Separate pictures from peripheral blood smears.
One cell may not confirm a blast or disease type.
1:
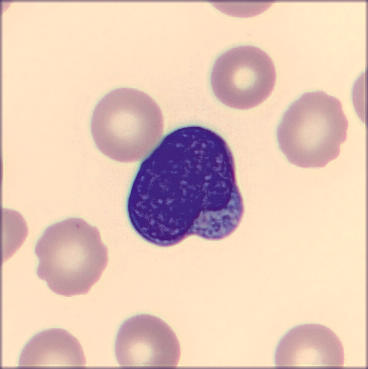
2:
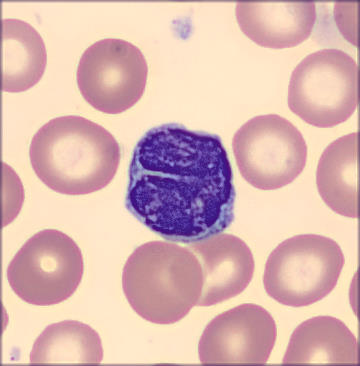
1: lymphoblast
2: follicular lymphoma cell